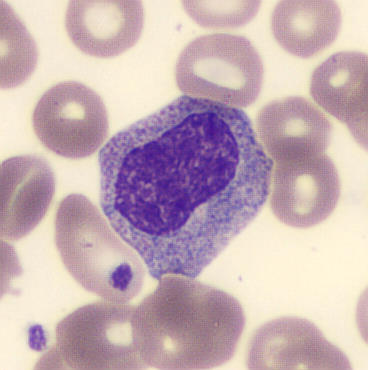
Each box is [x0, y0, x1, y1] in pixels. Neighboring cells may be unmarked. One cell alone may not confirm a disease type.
Blood smear, cell morphology.
[94, 91, 274, 282]: myelocyte